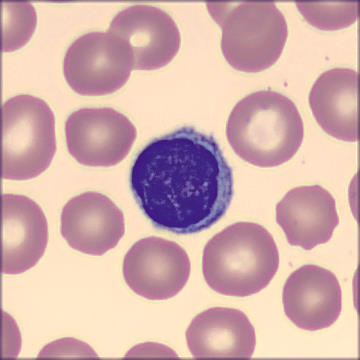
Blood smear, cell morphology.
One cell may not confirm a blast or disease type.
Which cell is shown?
Chronic lymphocytic leukemia cell.